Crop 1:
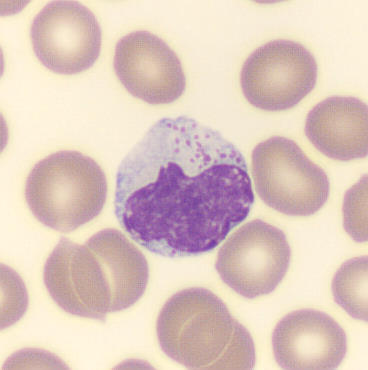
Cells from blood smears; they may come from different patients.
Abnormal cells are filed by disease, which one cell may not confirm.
Large granular lymphocyte.
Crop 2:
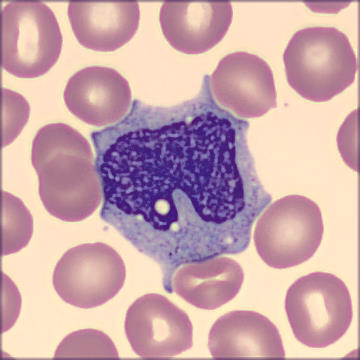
Monocyte.
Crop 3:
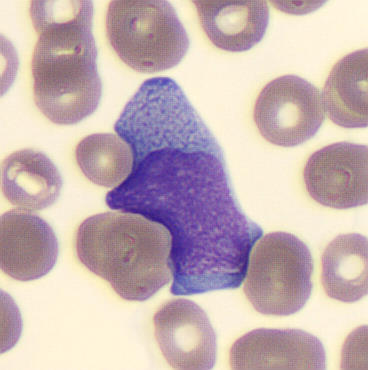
Undifferentiated blast.